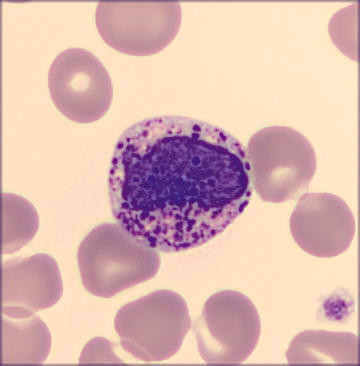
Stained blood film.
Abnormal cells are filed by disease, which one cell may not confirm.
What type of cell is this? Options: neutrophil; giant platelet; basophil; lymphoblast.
Basophil.